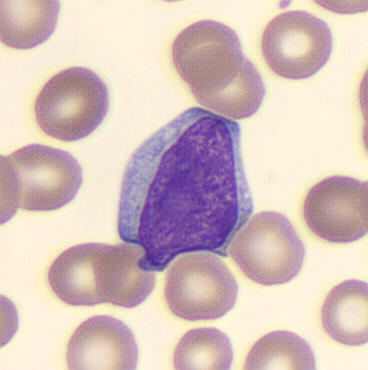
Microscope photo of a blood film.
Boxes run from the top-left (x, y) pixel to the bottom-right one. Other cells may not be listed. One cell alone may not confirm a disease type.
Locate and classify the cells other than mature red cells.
Lymphoblast: (113, 105) to (258, 272)